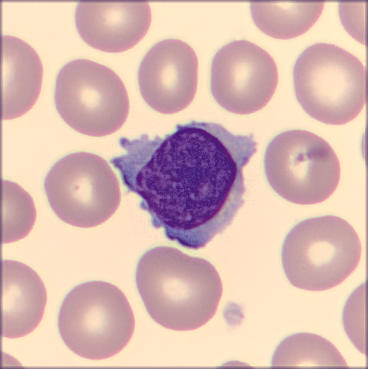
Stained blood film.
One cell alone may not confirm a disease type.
The cell is a marginal zone lymphoma cell.